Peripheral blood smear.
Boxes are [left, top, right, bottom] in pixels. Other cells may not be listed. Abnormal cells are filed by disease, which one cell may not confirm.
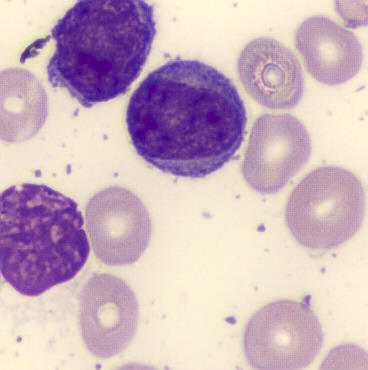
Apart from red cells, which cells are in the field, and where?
Lysed cell: [0, 157, 58, 345]
Lymphoblast: [45, 0, 158, 106]
Lymphoblast: [126, 57, 248, 182]
3 cells are marked: lymphoblast (2) and lysed cell (1).